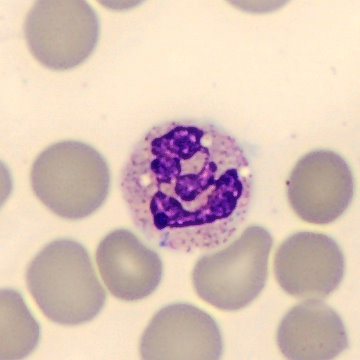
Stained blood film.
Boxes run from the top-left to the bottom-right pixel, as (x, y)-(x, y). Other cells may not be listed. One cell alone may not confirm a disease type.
Neutrophil: (117, 114)-(255, 255)